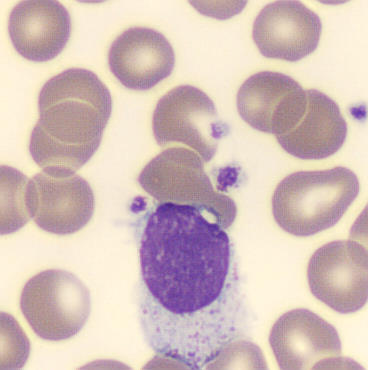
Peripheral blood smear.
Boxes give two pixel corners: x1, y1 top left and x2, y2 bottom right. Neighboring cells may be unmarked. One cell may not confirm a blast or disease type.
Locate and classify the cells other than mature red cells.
Large granular lymphocyte: x1=132 y1=190 x2=243 y2=367